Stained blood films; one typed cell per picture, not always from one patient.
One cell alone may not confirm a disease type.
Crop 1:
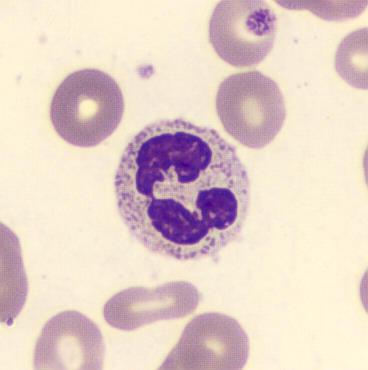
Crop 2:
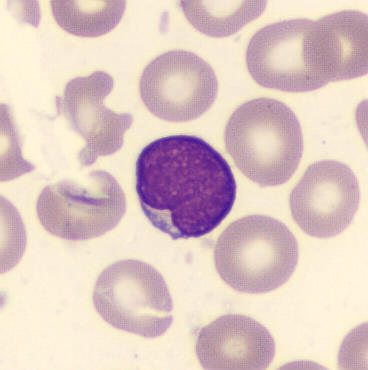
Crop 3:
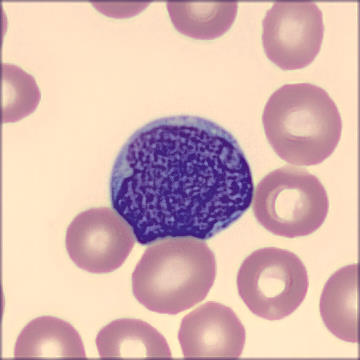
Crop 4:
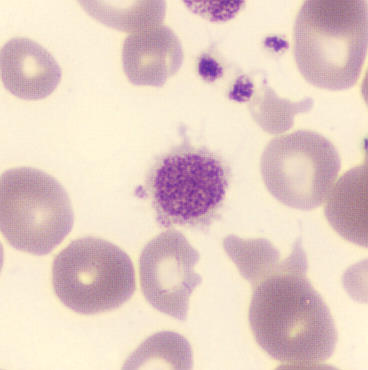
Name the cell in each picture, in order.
Crop 1: neutrophil
Crop 2: mantle cell lymphoma cell
Crop 3: undifferentiated blast
Crop 4: giant platelet